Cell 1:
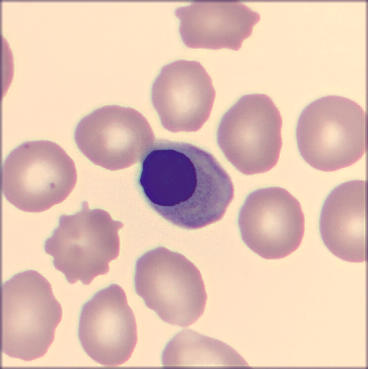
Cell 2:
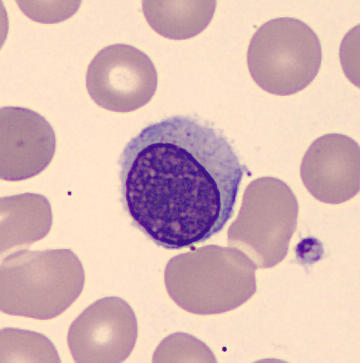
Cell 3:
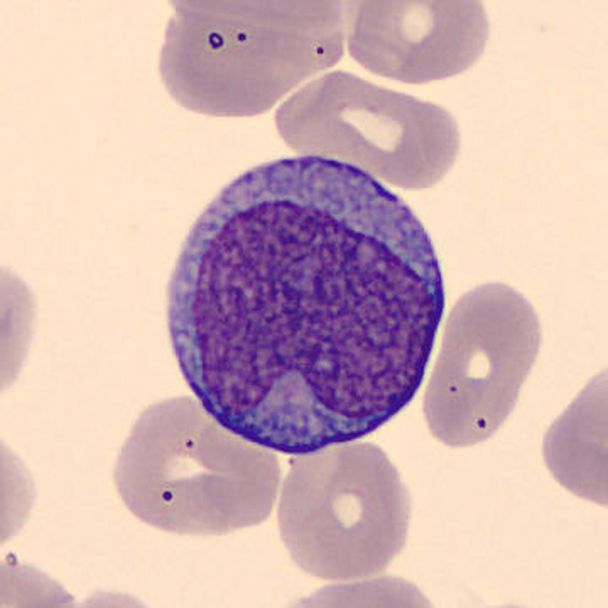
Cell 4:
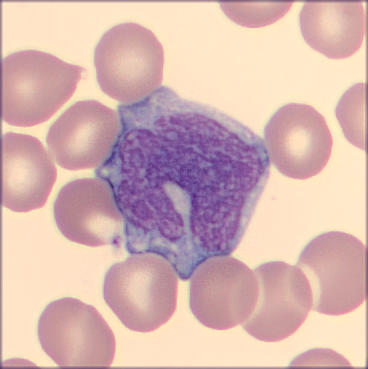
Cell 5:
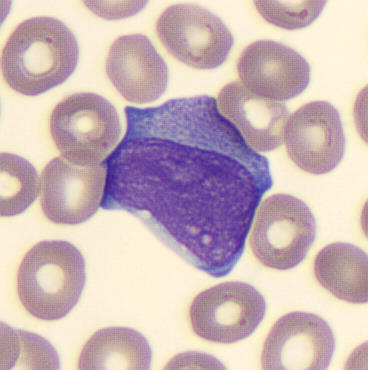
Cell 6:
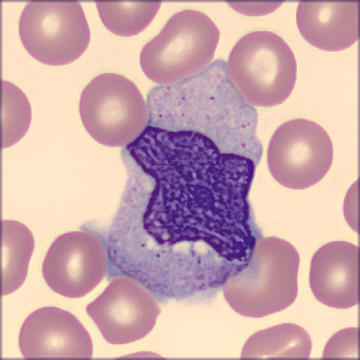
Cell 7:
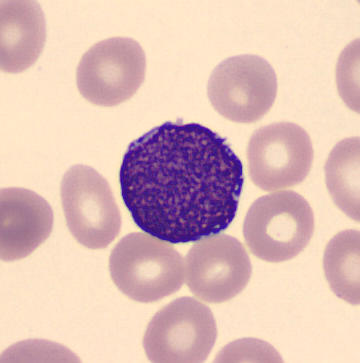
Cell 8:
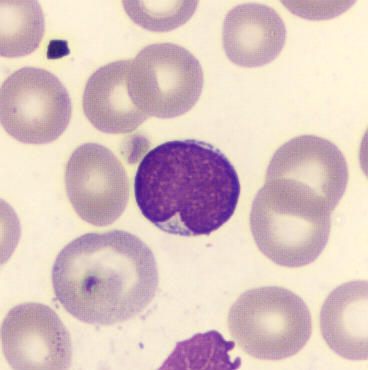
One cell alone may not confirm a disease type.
Stained blood films; one typed cell per picture, not always from one patient.
Cell 1: erythroblast
Cell 2: large granular lymphocyte
Cell 3: myeloblast
Cell 4: monocyte
Cell 5: undifferentiated blast
Cell 6: monocyte
Cell 7: lymphoblast
Cell 8: mantle cell lymphoma cell